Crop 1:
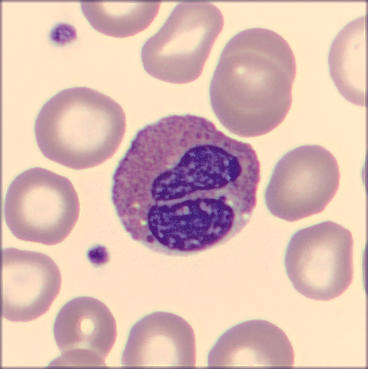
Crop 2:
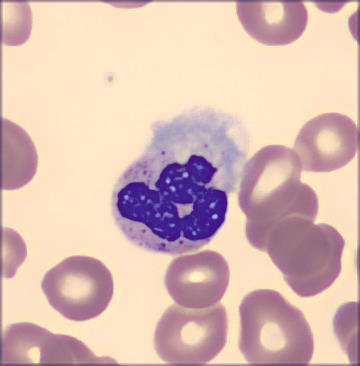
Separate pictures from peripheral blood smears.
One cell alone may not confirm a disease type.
Crop 1: eosinophil
Crop 2: neutrophil